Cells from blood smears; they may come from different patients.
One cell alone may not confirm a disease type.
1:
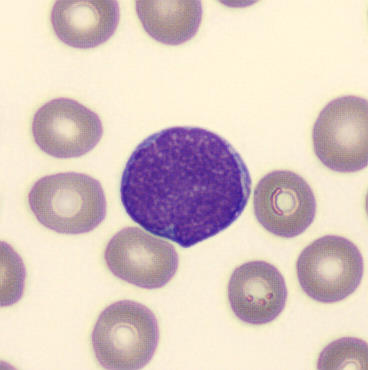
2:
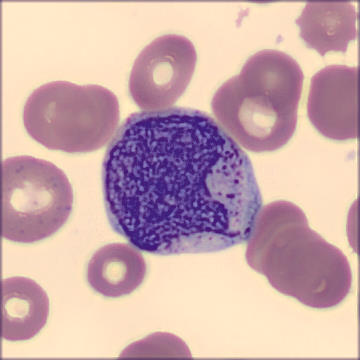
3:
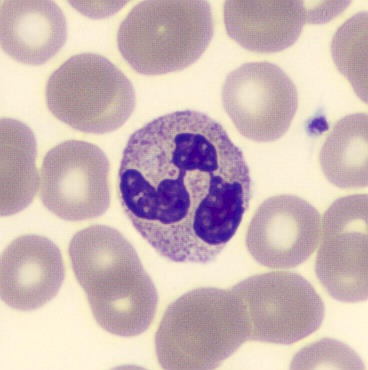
1: lymphoblast
2: acute promyelocytic leukemia (AML-M3) cell
3: neutrophil